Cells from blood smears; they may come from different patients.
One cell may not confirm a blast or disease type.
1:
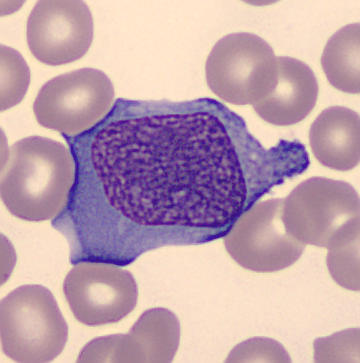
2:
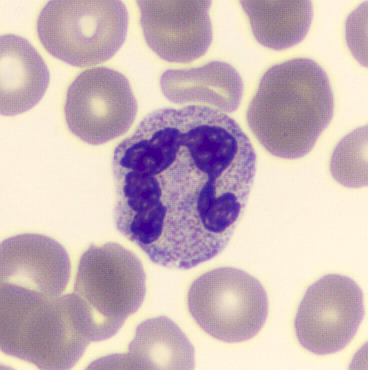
1: hyperbasophilic/activated lymphocyte
2: neutrophil